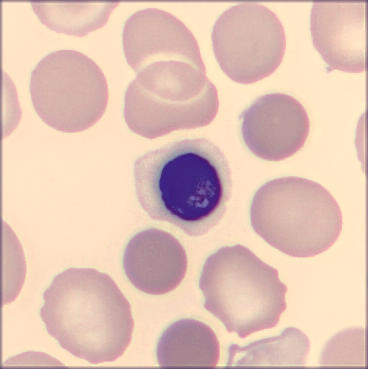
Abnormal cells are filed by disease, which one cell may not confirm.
Microscope photo of a blood film.
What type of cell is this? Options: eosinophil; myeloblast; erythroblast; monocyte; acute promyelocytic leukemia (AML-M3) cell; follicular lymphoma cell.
Erythroblast.